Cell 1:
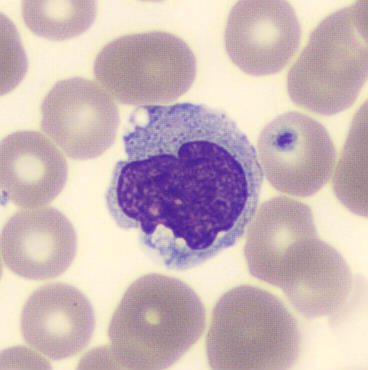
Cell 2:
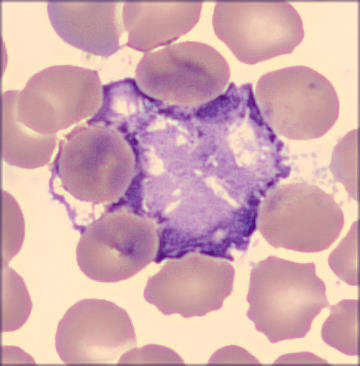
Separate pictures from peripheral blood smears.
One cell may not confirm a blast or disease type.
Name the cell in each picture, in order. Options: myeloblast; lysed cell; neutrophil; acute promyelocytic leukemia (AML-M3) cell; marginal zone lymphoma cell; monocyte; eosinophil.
Cell 1: monocyte
Cell 2: lysed cell